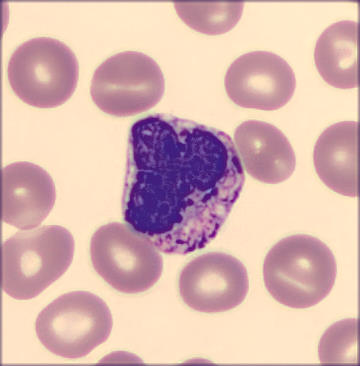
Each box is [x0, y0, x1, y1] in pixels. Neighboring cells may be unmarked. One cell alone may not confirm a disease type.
Blood smear, cell morphology.
Basophil: [119, 111, 245, 256]